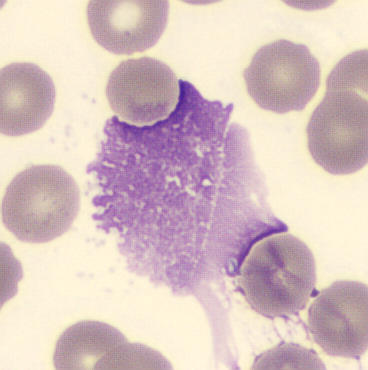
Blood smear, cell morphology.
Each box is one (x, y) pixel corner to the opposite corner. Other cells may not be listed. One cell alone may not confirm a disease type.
Lysed cell: (84, 78) to (275, 298)